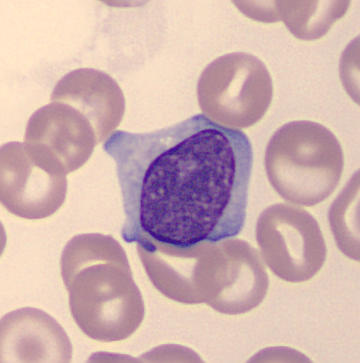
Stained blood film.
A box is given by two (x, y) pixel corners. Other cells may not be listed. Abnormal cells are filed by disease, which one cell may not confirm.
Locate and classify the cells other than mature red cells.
Hyperbasophilic/activated lymphocyte: (108, 113)-(254, 258)